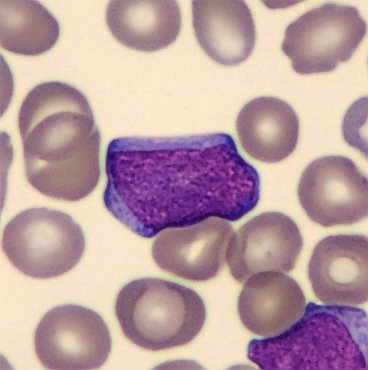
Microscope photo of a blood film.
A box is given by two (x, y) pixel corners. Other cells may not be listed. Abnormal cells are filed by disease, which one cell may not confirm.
Undifferentiated blast: (100, 128)-(260, 242)